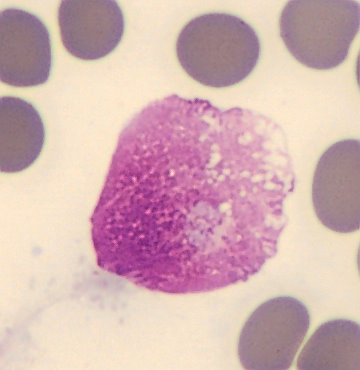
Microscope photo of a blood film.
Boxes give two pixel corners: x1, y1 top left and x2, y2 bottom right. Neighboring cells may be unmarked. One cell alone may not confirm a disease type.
Lysed cell: x1=87 y1=91 x2=292 y2=296